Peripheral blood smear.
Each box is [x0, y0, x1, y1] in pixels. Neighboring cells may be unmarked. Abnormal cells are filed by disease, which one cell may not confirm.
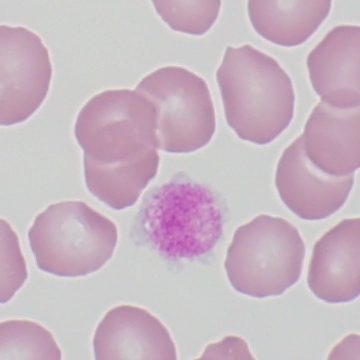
[132, 177, 229, 265]: giant platelet